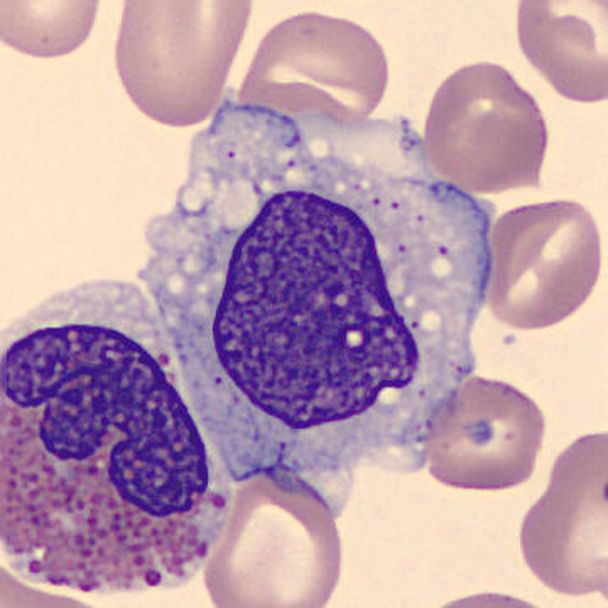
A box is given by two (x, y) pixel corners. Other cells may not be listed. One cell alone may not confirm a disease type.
Microscope photo of a blood film.
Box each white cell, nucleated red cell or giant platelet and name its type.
Eosinophil: (0, 273)-(220, 601)
Monocyte: (163, 106)-(455, 478)